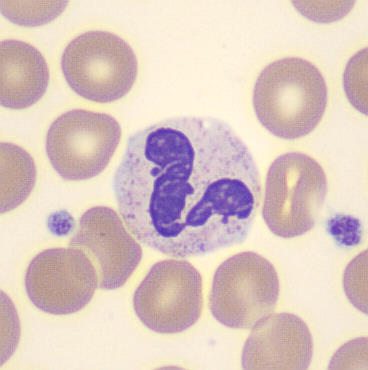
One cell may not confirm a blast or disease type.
Microscope photo of a blood film.
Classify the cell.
The cell is a neutrophil.